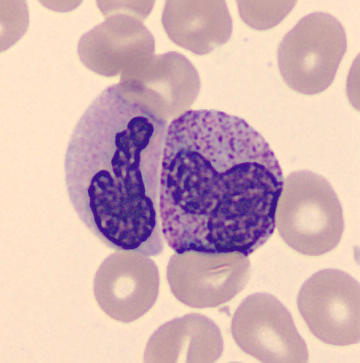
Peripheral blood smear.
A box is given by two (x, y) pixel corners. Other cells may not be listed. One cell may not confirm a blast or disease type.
Metamyelocyte: (156, 106)-(287, 261)